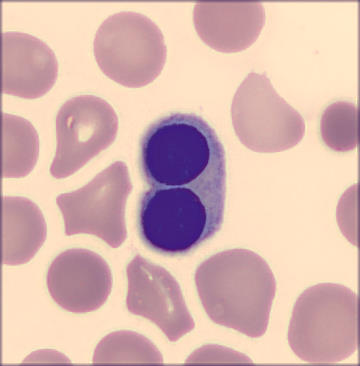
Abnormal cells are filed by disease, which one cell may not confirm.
Stained blood film.
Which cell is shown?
Erythroblast.